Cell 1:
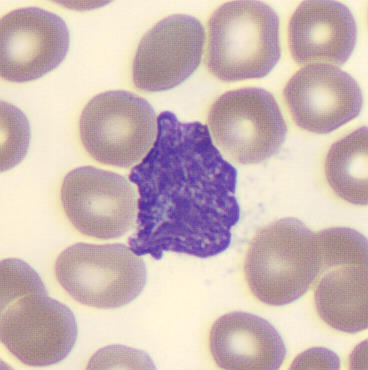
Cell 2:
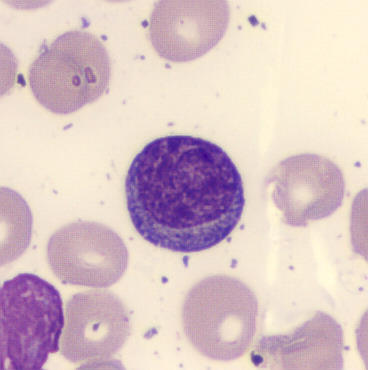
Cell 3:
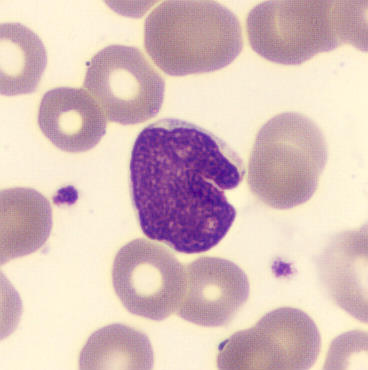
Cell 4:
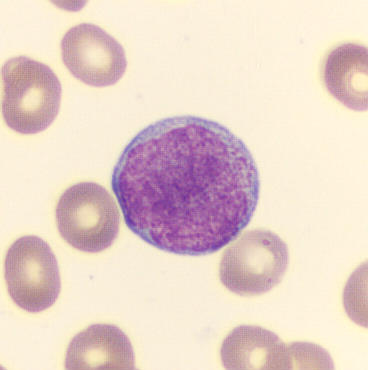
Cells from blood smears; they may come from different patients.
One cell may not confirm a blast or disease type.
Cell 1: lysed cell
Cell 2: lymphoblast
Cell 3: myeloblast
Cell 4: acute promyelocytic leukemia (AML-M3) cell